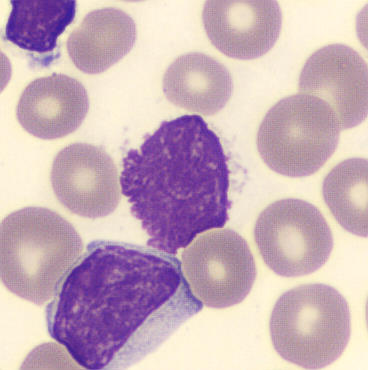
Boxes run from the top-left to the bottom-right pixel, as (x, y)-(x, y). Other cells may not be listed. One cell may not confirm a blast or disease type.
Microscope photo of a blood film.
(51, 249)-(182, 346): lymphocyte
(120, 111)-(234, 252): lysed cell